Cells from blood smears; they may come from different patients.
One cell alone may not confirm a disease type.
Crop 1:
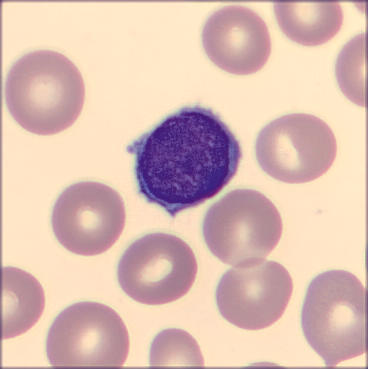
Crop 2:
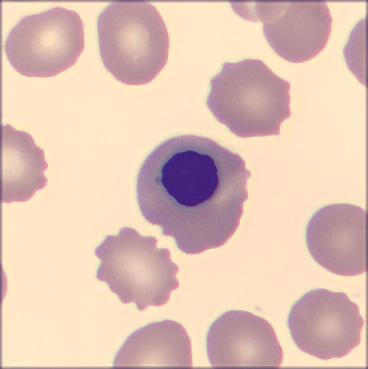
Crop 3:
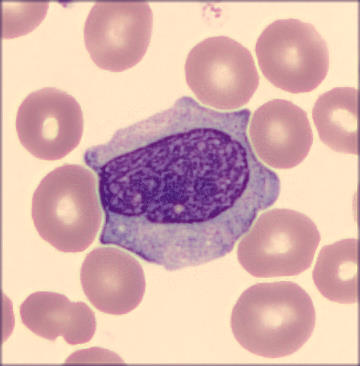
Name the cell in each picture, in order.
Crop 1: follicular lymphoma cell
Crop 2: erythroblast
Crop 3: monocyte